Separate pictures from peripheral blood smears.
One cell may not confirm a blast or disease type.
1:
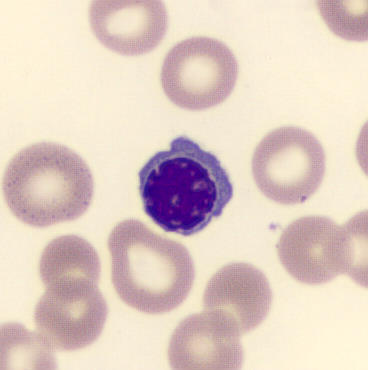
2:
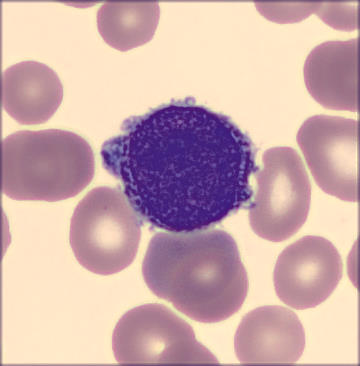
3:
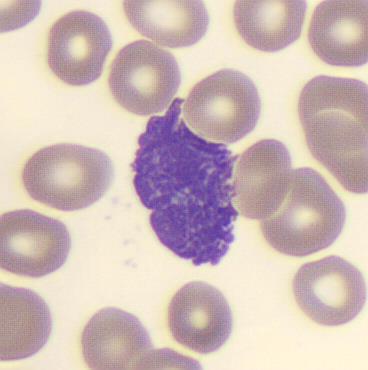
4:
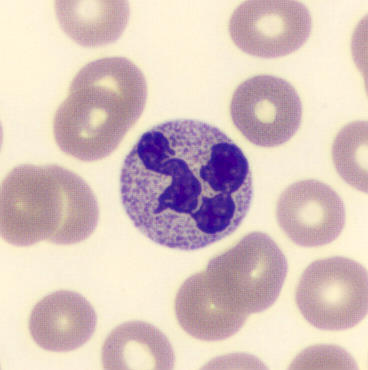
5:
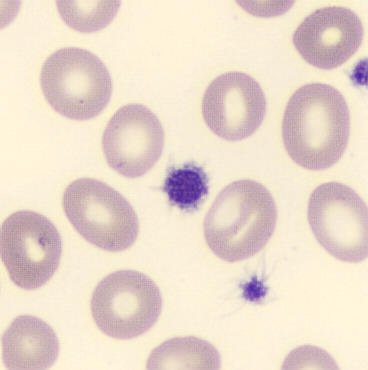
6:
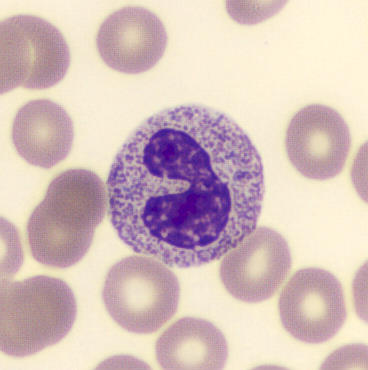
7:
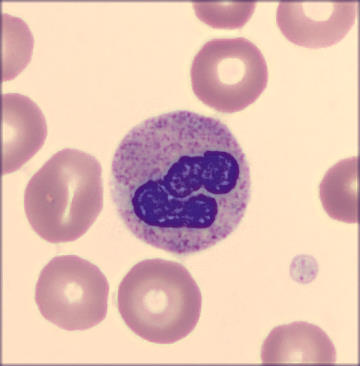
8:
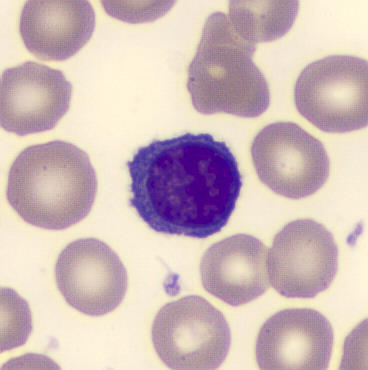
1: erythroblast
2: acute promyelocytic leukemia (AML-M3) cell
3: lysed cell
4: neutrophil
5: giant platelet
6: metamyelocyte
7: neutrophil
8: lymphocyte